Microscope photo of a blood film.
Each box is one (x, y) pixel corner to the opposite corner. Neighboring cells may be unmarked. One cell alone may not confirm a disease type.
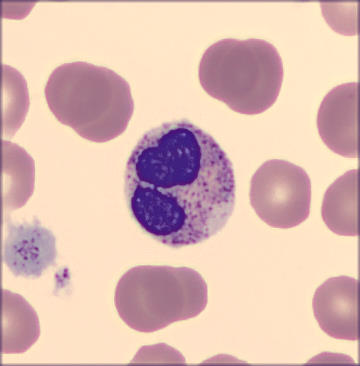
Neutrophil: (124, 118) to (236, 250)